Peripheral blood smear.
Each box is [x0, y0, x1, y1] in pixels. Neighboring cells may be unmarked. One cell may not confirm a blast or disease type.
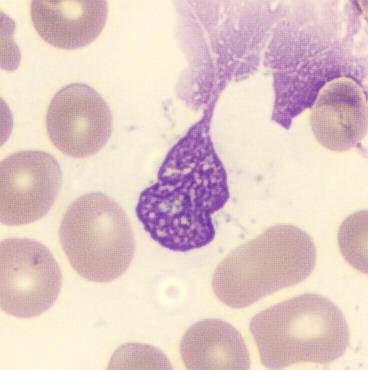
Lysed cell: [132, 120, 231, 254]